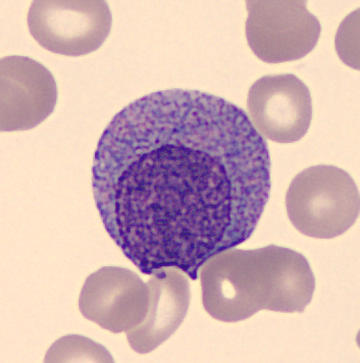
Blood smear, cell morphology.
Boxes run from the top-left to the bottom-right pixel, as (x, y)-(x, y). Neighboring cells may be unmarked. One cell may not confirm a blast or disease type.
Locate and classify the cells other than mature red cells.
Monocyte: (91, 85)-(269, 283)